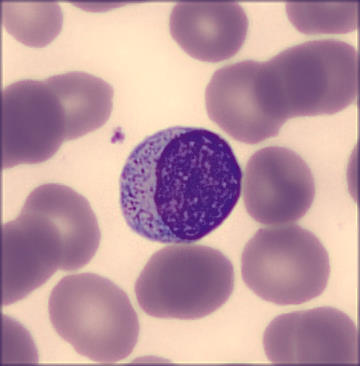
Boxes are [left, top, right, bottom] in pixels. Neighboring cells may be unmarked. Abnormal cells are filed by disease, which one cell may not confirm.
Microscope photo of a blood film.
[117, 124, 243, 244]: large granular lymphocyte